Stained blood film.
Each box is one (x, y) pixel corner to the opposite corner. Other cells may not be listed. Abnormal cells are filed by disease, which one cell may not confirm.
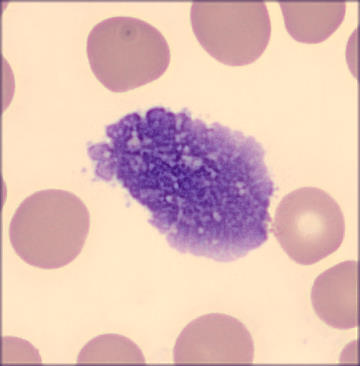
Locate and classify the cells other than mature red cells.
Lysed cell: (90, 103) to (276, 265)